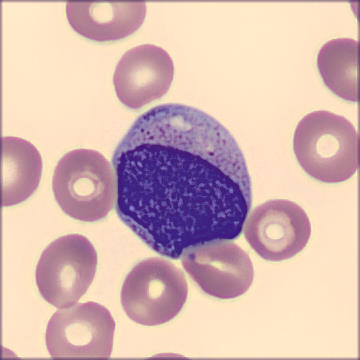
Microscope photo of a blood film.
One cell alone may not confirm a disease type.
The cell is an acute promyelocytic leukemia (AML-M3) cell.